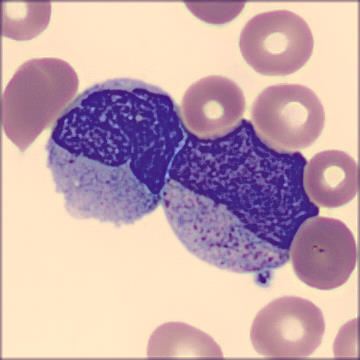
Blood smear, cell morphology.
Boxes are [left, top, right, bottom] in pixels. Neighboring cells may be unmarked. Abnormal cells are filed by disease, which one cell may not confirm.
[50, 69, 166, 216]: monocyte
[161, 119, 319, 274]: acute promyelocytic leukemia (AML-M3) cell